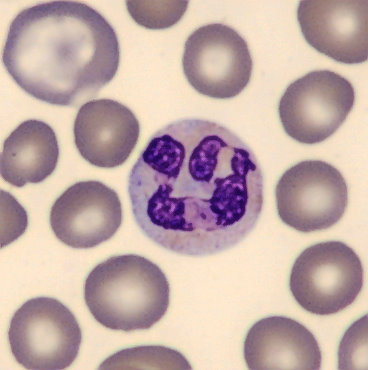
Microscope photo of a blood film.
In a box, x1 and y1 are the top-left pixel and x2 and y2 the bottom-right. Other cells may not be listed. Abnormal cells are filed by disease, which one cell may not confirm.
Neutrophil: x1=126 y1=115 x2=265 y2=260